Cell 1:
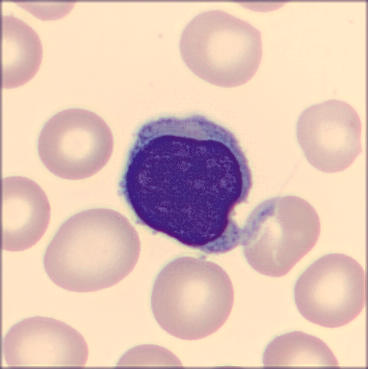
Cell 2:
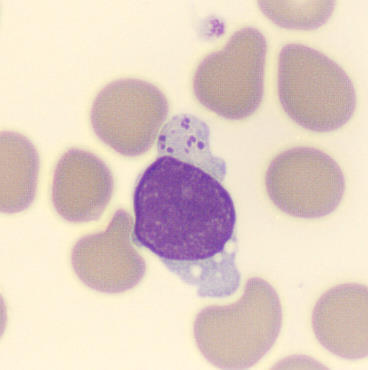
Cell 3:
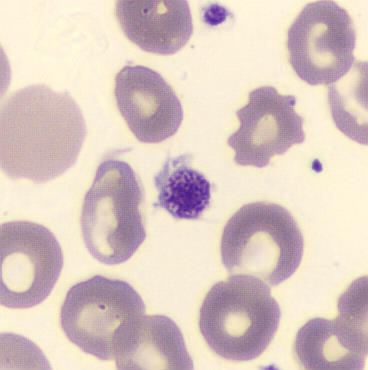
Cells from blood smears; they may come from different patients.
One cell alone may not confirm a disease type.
Cell 1: Sézary cell
Cell 2: large granular lymphocyte
Cell 3: giant platelet